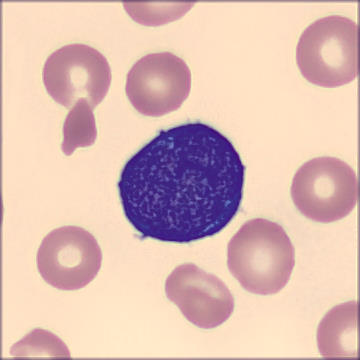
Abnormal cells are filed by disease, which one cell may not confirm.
Microscope photo of a blood film.
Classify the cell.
This is an acute promyelocytic leukemia (AML-M3) cell.